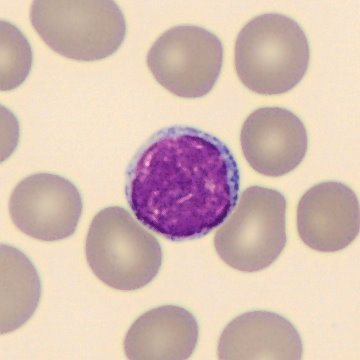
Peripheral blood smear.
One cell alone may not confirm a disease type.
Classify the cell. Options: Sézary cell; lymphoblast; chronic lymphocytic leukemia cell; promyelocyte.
Chronic lymphocytic leukemia cell.